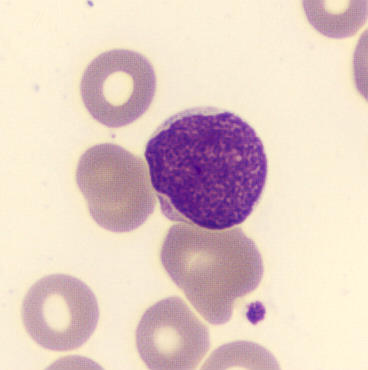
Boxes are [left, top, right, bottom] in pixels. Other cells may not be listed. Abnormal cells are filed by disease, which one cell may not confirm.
Blood smear, cell morphology.
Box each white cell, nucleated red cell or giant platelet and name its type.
Myeloblast: [143, 103, 272, 231]